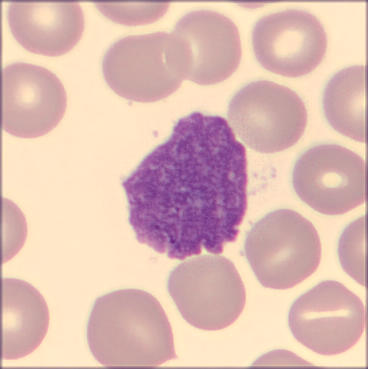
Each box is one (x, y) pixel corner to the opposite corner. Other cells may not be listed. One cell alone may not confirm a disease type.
Blood smear, cell morphology.
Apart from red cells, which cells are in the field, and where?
Lysed cell: (122, 112) to (250, 261)